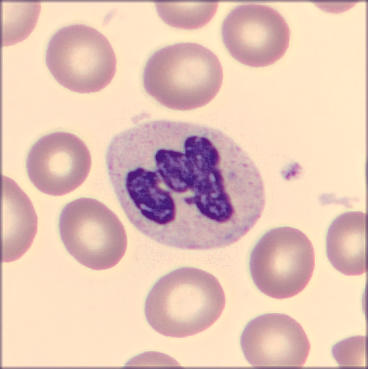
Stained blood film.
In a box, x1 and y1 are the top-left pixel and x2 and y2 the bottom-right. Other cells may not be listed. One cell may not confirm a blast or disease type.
x1=105 y1=117 x2=265 y2=253: neutrophil